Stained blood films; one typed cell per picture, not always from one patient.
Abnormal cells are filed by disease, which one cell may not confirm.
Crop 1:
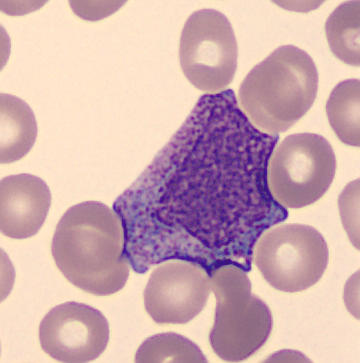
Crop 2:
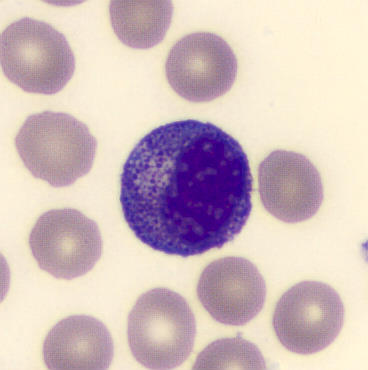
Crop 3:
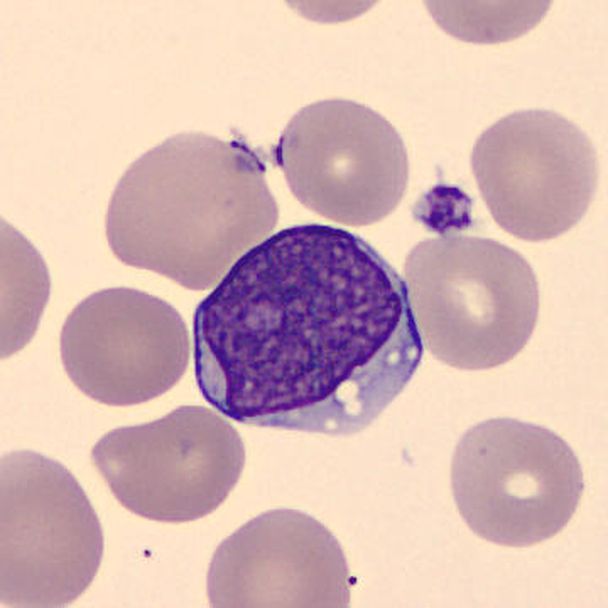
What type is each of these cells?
Crop 1: promyelocyte
Crop 2: promyelocyte
Crop 3: marginal zone lymphoma cell